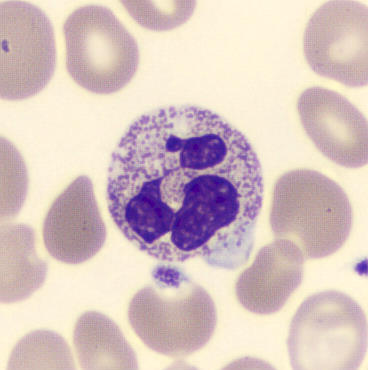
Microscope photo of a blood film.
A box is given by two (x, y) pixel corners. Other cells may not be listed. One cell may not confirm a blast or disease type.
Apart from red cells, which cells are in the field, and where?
Neutrophil: (103, 102)-(265, 270)